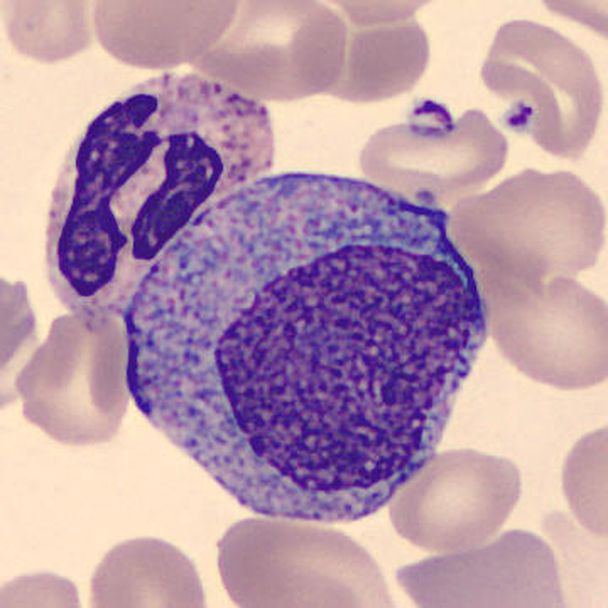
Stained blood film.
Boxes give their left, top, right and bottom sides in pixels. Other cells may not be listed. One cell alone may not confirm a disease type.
Promyelocyte: left=117, top=170, right=491, bottom=524